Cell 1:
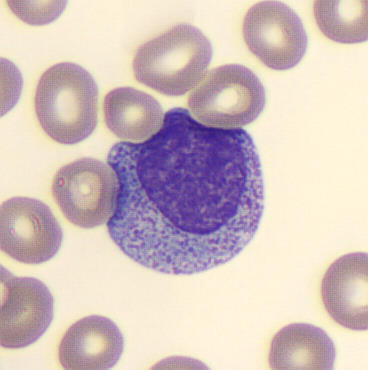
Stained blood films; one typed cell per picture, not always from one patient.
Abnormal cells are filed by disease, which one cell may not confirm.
Myelocyte.
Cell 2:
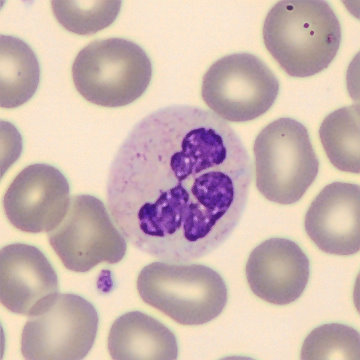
Neutrophil.
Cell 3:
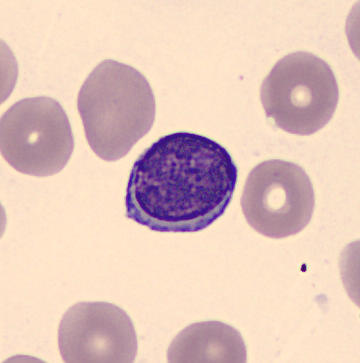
Chronic lymphocytic leukemia cell.
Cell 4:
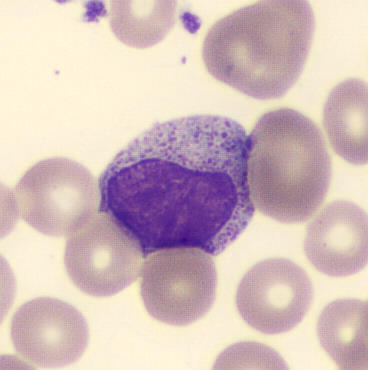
Myelocyte.